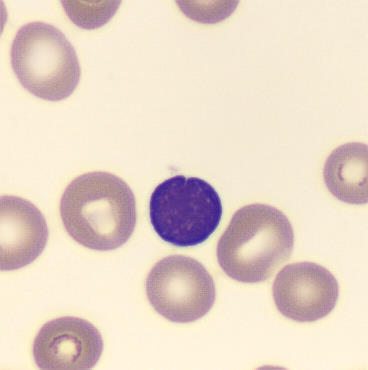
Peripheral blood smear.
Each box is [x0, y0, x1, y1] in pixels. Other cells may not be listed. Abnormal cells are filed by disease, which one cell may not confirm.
Follicular lymphoma cell: [146, 173, 224, 249]